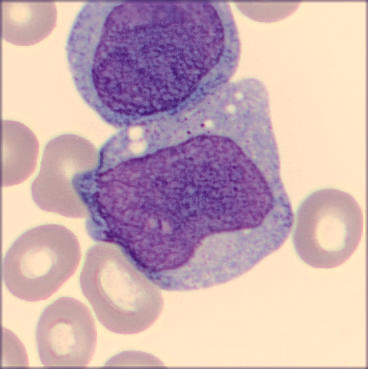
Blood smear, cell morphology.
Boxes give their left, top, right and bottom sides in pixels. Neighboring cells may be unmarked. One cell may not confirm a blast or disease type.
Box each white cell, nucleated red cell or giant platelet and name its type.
Monoblast: left=54, top=0, right=245, bottom=113
Monoblast: left=78, top=81, right=293, bottom=294